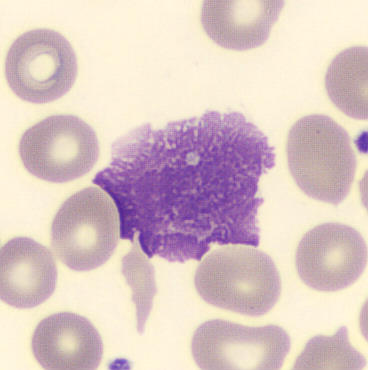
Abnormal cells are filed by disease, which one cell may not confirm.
Peripheral blood smear.
This is a lysed cell.